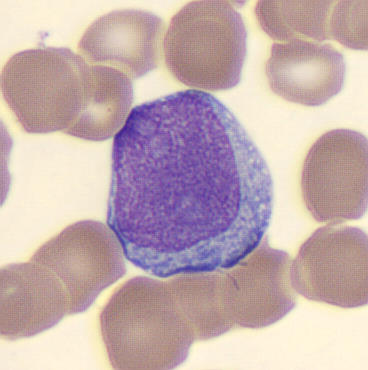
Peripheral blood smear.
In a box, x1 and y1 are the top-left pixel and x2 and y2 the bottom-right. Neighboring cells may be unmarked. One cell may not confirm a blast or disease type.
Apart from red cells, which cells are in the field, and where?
Monoblast: x1=103 y1=84 x2=278 y2=282